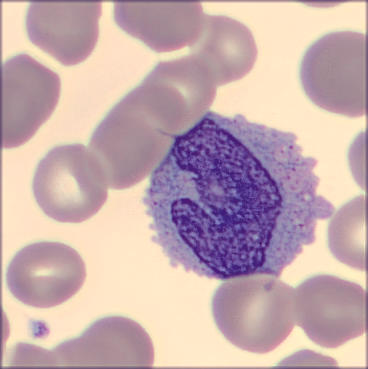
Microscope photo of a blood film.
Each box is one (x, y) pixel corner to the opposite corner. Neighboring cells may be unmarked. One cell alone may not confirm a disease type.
Monocyte: (144, 108) to (322, 283)